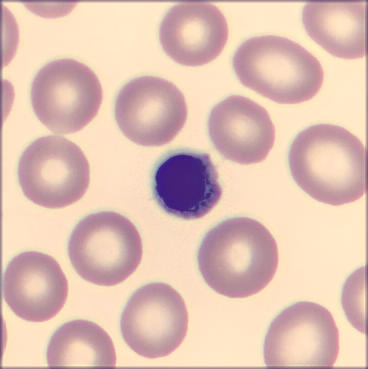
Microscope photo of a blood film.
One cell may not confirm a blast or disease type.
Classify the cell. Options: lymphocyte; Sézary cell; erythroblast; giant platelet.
Erythroblast.